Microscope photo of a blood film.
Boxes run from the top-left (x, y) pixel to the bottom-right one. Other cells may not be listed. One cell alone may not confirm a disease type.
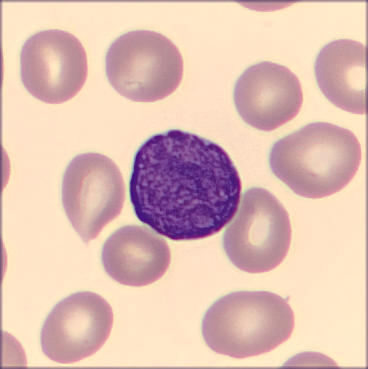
Lymphoblast: (127, 127) to (242, 241)